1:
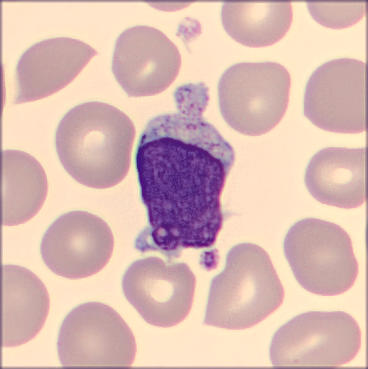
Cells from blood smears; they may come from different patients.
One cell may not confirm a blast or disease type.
Large granular lymphocyte.
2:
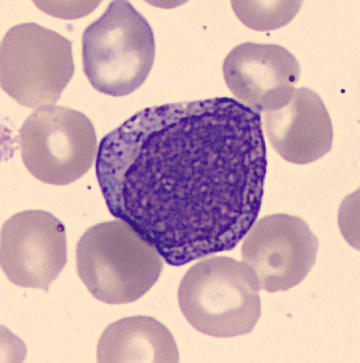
Promyelocyte.
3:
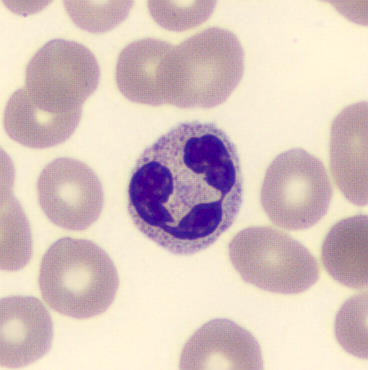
Neutrophil.
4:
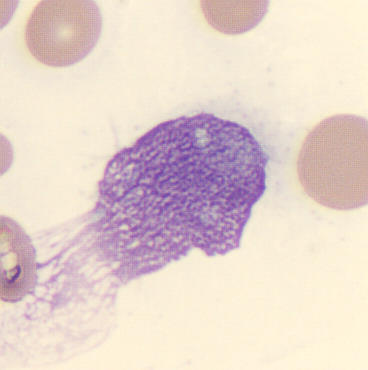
Lysed cell.
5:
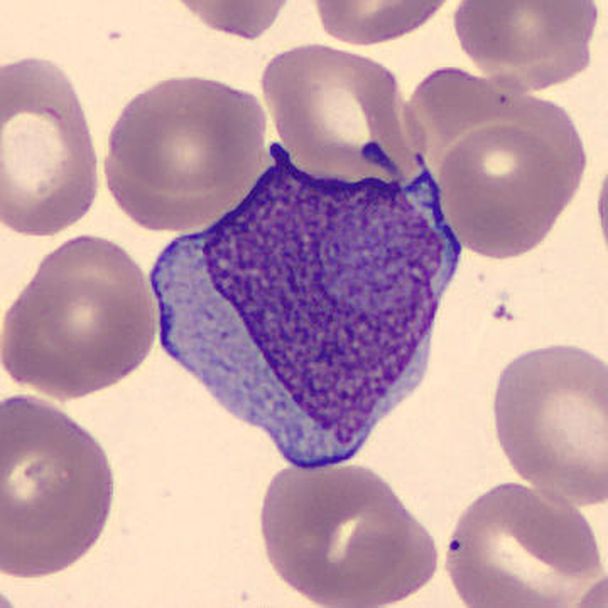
Myeloblast.
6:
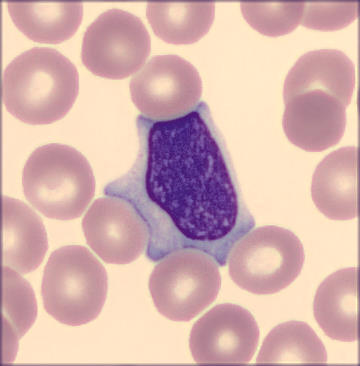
Hyperbasophilic/activated lymphocyte.
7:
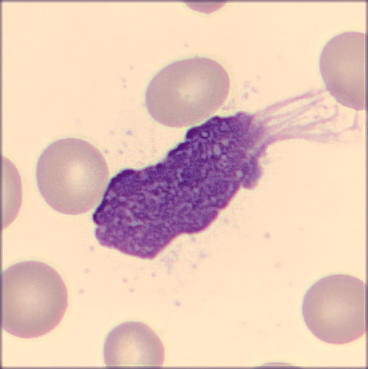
Lysed cell.
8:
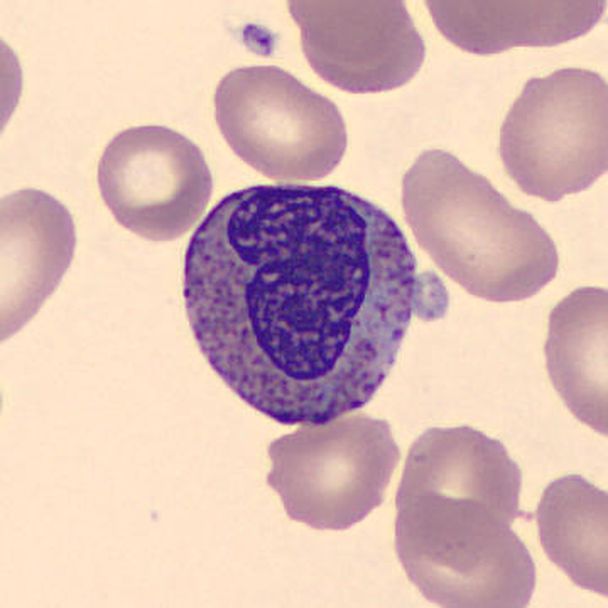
Metamyelocyte.